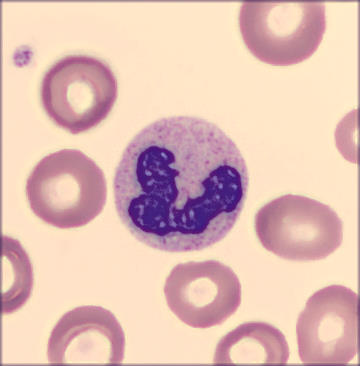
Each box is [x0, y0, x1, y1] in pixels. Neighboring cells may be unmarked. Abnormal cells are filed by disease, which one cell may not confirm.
Blood smear, cell morphology.
[111, 114, 250, 256]: neutrophil